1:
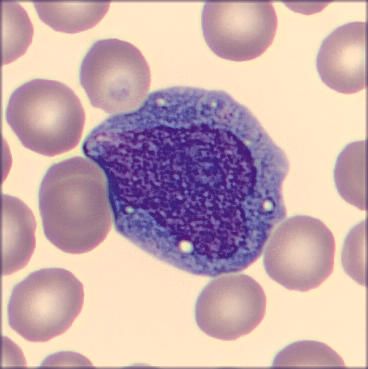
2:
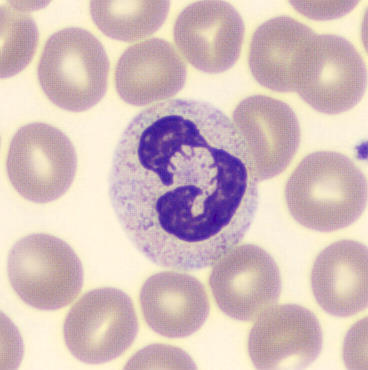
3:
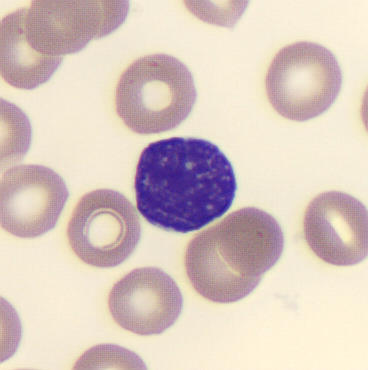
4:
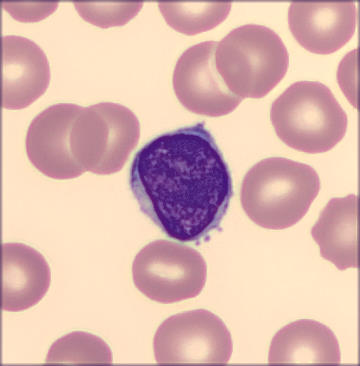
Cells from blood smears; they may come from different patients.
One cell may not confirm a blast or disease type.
1: monoblast
2: neutrophil
3: lymphoblast
4: lymphocyte